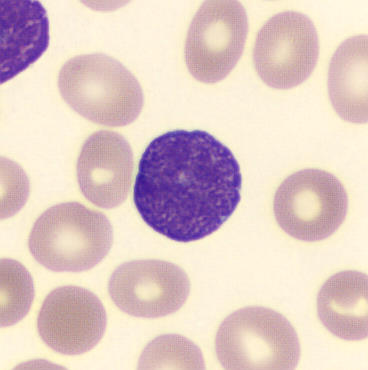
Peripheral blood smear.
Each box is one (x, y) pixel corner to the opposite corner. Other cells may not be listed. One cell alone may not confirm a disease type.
Mantle cell lymphoma cell: (131, 124) to (244, 243)